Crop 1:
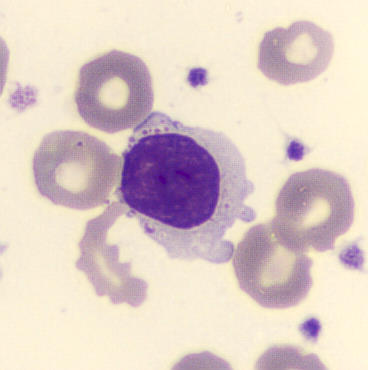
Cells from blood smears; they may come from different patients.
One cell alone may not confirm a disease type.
Large granular lymphocyte.
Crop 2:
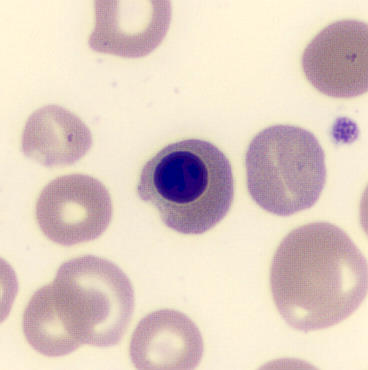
Erythroblast.